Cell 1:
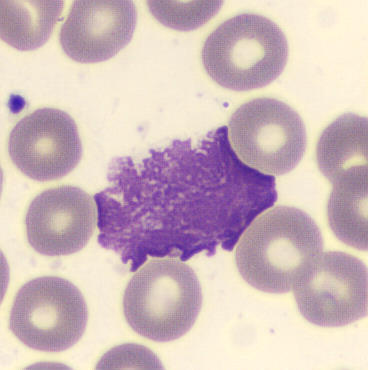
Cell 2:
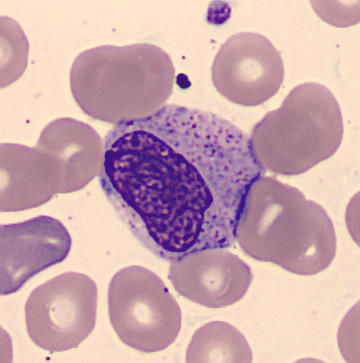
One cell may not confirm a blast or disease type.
Cells from blood smears; they may come from different patients.
Cell 1: lysed cell
Cell 2: myelocyte